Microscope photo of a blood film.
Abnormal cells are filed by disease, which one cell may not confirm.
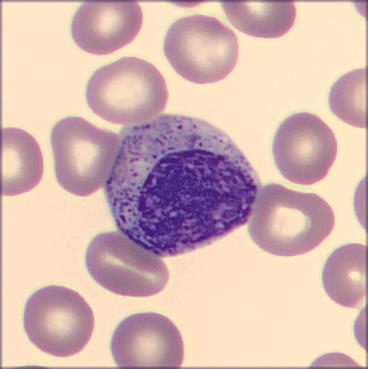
Myelocyte.